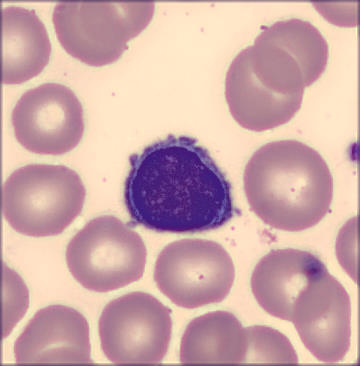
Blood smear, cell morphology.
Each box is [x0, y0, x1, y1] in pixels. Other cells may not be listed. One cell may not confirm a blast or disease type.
[122, 131, 233, 235]: large granular lymphocyte